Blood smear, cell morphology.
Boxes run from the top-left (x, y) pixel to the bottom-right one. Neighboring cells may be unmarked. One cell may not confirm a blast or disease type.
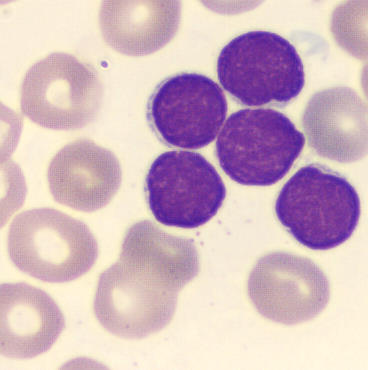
5 cells are marked: follicular lymphoma cell (5).
(120, 136) to (224, 235): follicular lymphoma cell
(145, 69) to (226, 148): follicular lymphoma cell
(214, 27) to (306, 106): follicular lymphoma cell
(214, 107) to (305, 185): follicular lymphoma cell
(274, 163) to (361, 251): follicular lymphoma cell